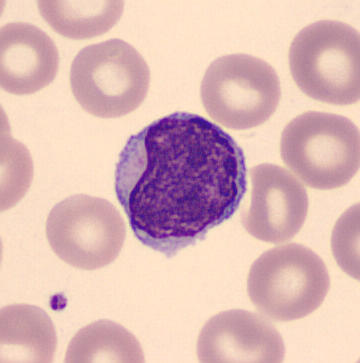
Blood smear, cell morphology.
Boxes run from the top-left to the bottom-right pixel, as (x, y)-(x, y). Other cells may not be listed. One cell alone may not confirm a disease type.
Chronic lymphocytic leukemia cell: (113, 110)-(249, 256)